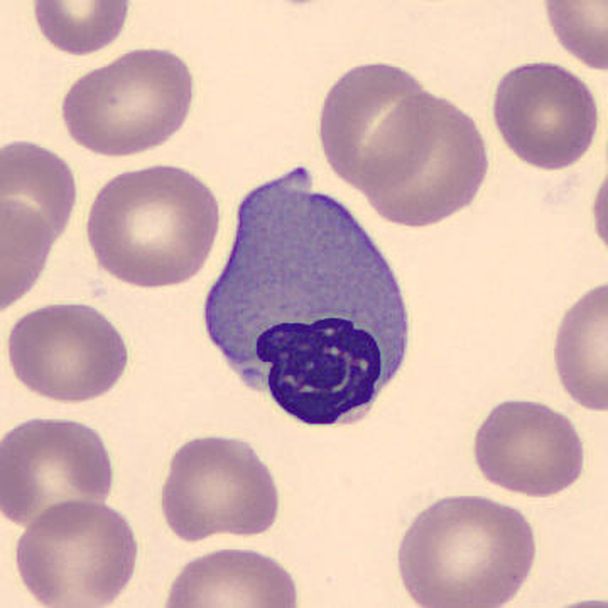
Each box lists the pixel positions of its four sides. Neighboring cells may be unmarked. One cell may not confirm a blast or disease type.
Blood smear, cell morphology.
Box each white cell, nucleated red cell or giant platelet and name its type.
Erythroblast: left=203, top=166, right=413, bottom=428